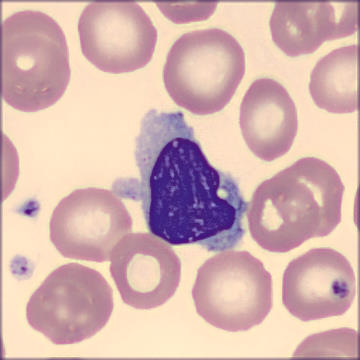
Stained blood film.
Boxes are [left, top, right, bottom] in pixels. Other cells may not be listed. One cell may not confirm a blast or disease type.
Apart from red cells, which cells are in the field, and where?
Large granular lymphocyte: [134, 109, 246, 253]